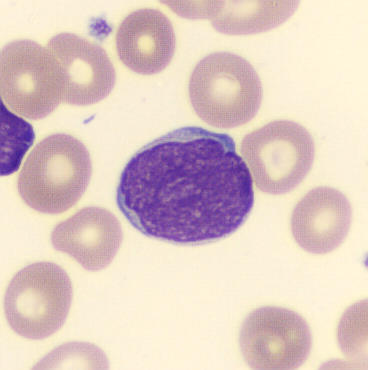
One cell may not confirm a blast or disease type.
Stained blood film.
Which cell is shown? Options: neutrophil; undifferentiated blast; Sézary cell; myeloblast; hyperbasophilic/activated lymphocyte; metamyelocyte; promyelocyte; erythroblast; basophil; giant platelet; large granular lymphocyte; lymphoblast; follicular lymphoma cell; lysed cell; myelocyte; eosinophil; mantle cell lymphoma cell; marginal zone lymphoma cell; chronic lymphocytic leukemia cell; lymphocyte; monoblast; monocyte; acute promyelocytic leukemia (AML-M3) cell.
The cell is a mantle cell lymphoma cell.